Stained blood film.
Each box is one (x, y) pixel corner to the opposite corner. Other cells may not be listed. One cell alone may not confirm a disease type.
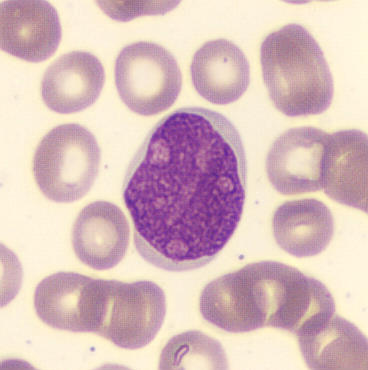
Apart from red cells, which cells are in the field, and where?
Lymphoblast: (120, 107) to (251, 272)